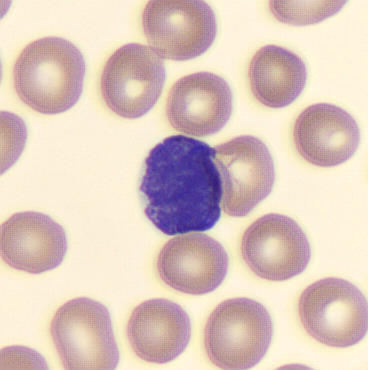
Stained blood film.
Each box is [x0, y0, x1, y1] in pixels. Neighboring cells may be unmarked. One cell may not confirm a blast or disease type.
[135, 133, 228, 236]: lymphoblast